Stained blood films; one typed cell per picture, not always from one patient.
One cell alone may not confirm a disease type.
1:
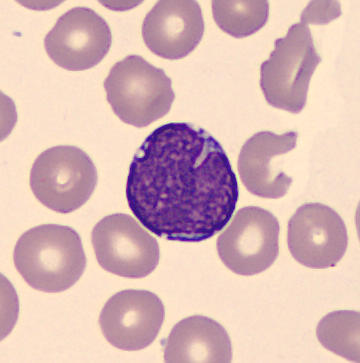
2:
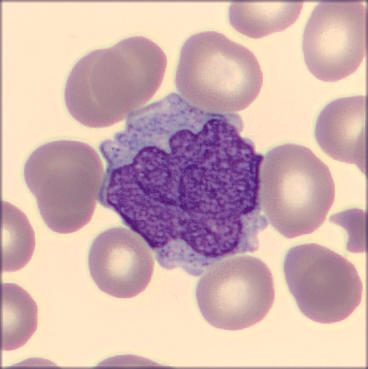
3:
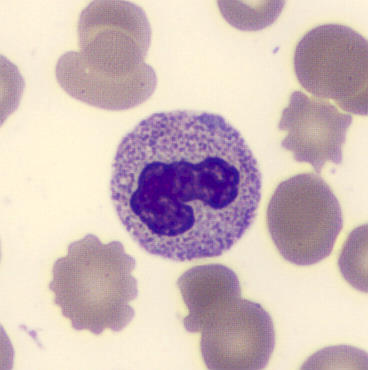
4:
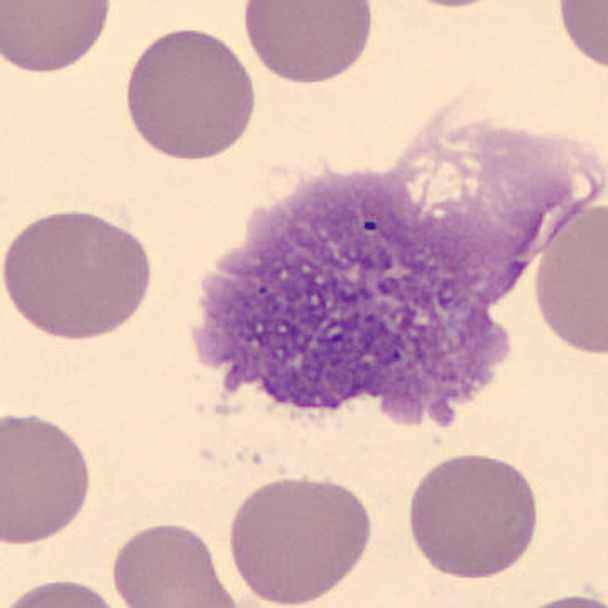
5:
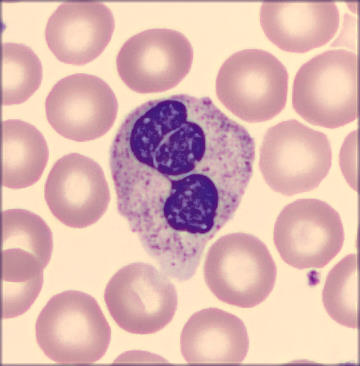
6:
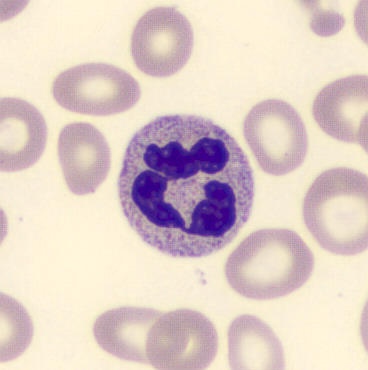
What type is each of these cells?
1: lymphoblast
2: monoblast
3: neutrophil
4: lysed cell
5: neutrophil
6: neutrophil